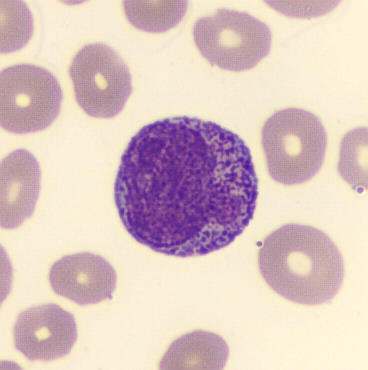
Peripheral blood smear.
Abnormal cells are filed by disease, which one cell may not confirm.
Classified as an acute promyelocytic leukemia (AML-M3) cell.